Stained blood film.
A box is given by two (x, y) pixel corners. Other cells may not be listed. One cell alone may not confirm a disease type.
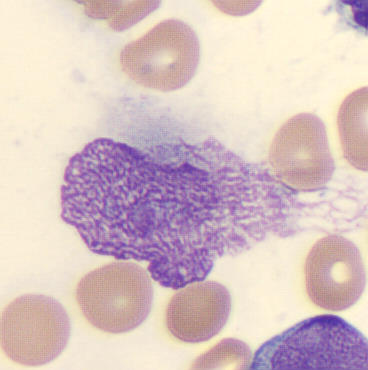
Lysed cell: (57, 90)-(302, 293)